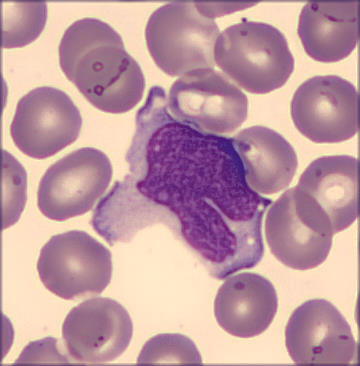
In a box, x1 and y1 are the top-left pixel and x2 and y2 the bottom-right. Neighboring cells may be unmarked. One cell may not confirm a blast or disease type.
Blood smear, cell morphology.
x1=126 y1=86 x2=263 y2=282: hyperbasophilic/activated lymphocyte